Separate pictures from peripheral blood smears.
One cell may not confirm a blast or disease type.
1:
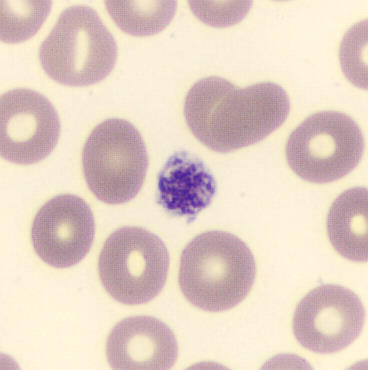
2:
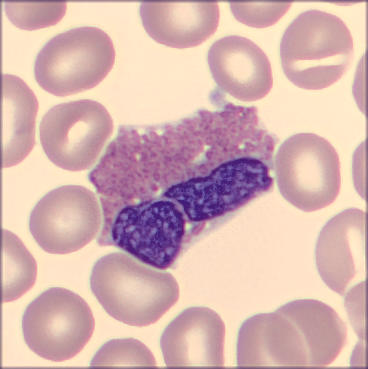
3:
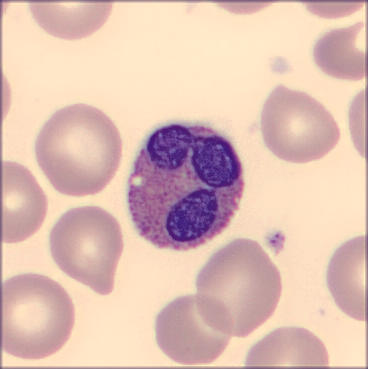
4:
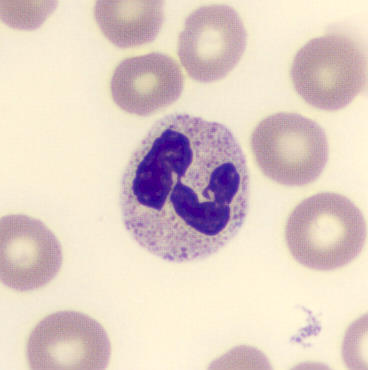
1: giant platelet
2: eosinophil
3: eosinophil
4: neutrophil